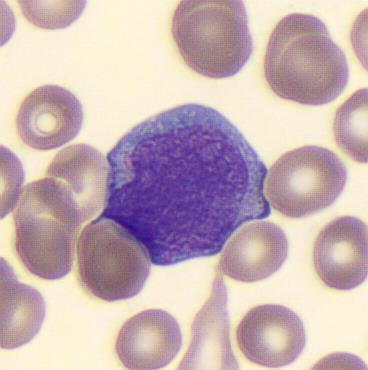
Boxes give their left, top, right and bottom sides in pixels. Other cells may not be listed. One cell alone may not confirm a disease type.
Peripheral blood smear.
Myeloblast: left=99, top=99, right=273, bottom=267